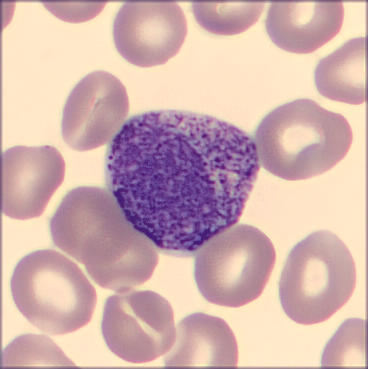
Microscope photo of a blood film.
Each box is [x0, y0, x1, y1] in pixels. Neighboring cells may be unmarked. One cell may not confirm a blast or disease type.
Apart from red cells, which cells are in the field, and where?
Promyelocyte: [101, 104, 259, 255]